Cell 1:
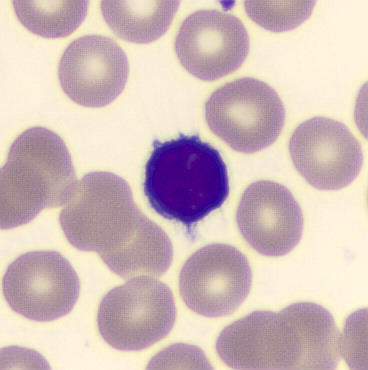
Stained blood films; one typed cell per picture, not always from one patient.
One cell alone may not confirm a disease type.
Lymphocyte.
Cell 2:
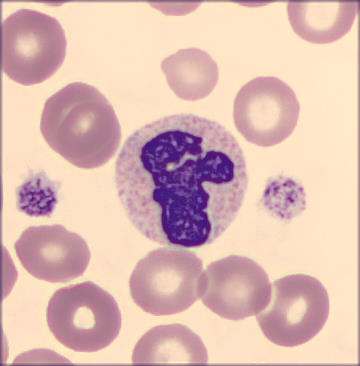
Neutrophil.
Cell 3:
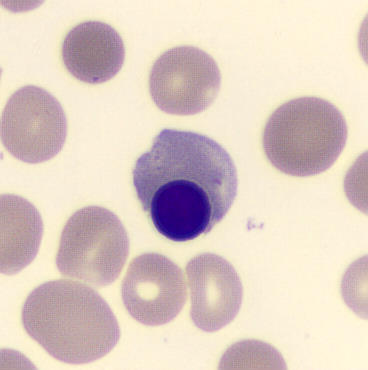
Erythroblast.